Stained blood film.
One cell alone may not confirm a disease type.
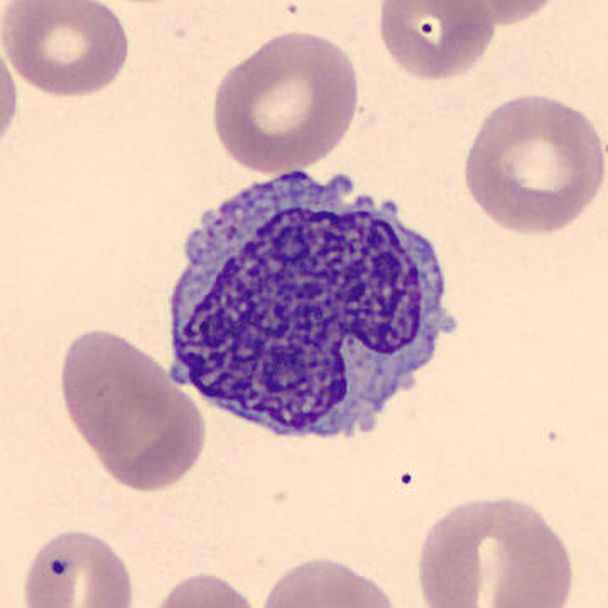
Monoblast.